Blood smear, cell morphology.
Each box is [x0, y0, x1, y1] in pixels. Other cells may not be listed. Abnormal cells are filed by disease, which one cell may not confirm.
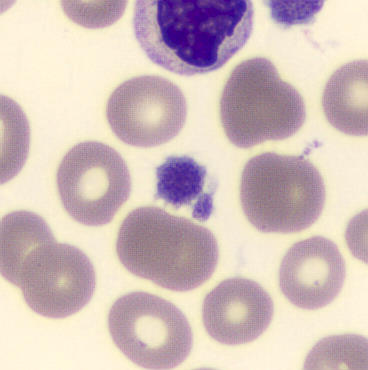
Giant platelet: [112, 132, 239, 210]